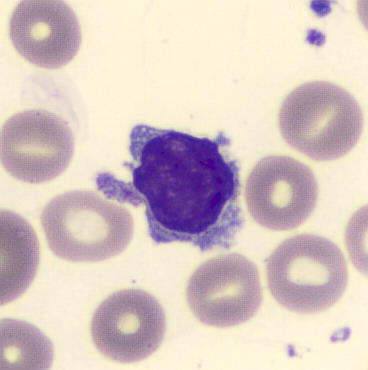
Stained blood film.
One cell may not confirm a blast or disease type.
Lymphocyte.